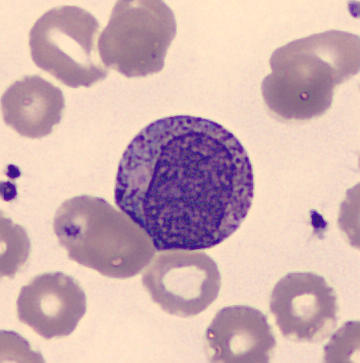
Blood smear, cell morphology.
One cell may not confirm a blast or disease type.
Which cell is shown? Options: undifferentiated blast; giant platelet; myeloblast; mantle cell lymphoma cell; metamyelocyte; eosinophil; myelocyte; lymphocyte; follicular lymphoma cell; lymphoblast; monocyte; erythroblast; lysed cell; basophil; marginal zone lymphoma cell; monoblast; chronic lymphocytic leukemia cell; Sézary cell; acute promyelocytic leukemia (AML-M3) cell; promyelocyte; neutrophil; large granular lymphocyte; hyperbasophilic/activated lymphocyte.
The cell is a myelocyte.